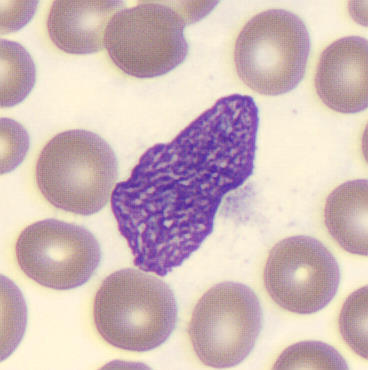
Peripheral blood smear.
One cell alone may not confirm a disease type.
Classified as a lysed cell.